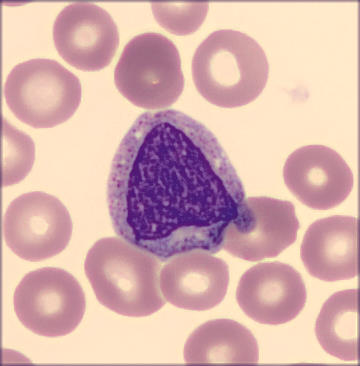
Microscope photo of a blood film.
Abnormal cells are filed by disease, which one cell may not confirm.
Classified as a myelocyte.